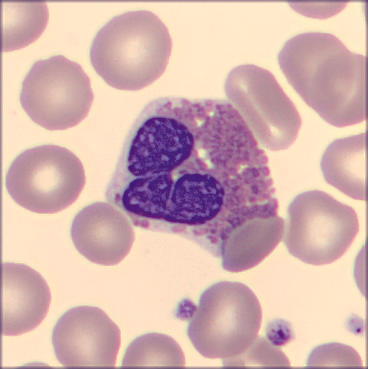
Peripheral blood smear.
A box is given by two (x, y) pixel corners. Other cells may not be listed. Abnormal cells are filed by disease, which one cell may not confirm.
Eosinophil: (104, 94)-(280, 261)